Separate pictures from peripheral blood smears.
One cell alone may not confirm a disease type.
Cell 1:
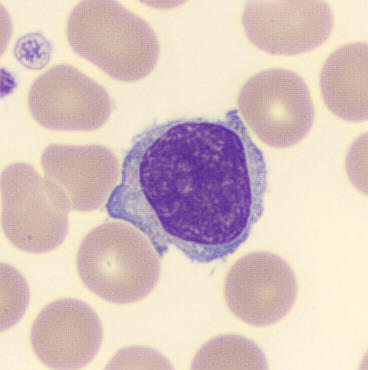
Hyperbasophilic/activated lymphocyte.
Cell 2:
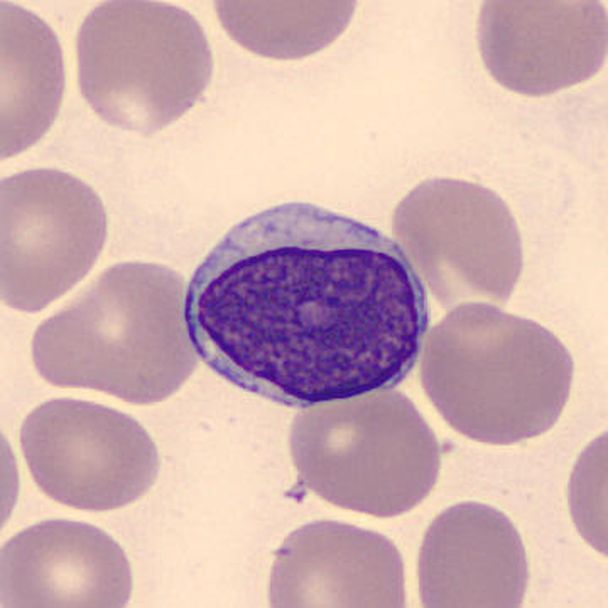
Marginal zone lymphoma cell.